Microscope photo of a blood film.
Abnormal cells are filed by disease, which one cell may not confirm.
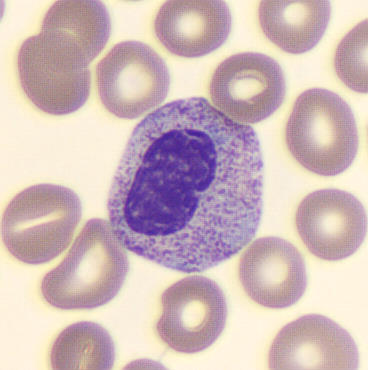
Classified as a metamyelocyte.